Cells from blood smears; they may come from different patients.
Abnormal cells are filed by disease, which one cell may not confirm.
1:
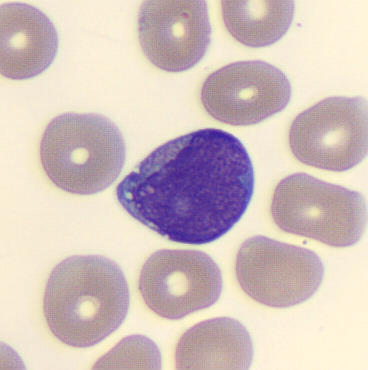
Myeloblast.
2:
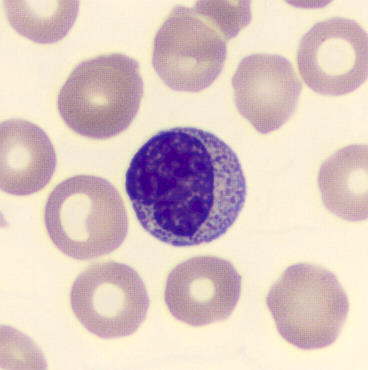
Metamyelocyte.
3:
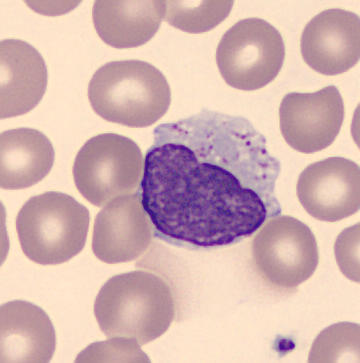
Large granular lymphocyte.
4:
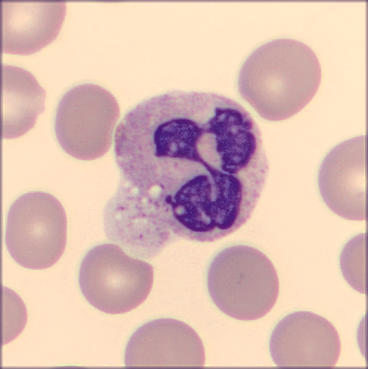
Neutrophil.